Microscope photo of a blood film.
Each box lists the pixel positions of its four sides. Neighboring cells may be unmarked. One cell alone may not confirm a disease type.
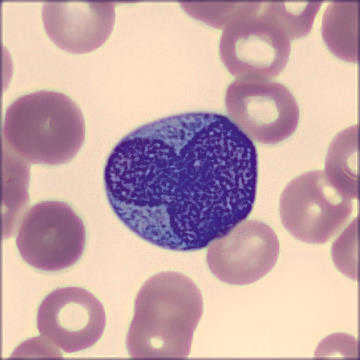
Myeloblast: left=102, top=106, right=261, bottom=252